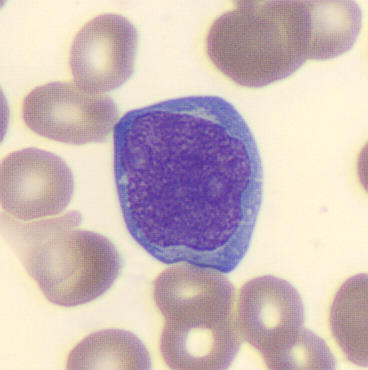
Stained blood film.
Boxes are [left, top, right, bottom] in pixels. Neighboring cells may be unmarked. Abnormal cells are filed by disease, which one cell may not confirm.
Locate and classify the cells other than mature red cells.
Undifferentiated blast: [110, 89, 269, 280]